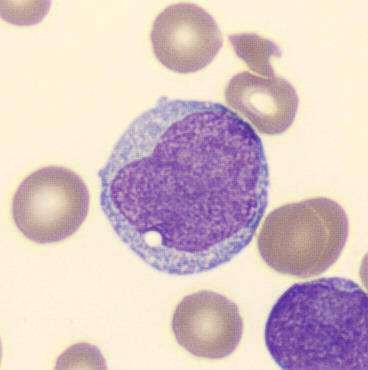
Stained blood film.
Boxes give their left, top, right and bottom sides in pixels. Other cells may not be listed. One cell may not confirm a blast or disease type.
left=95, top=94, right=274, bottom=278: monoblast
left=249, top=266, right=346, bottom=370: monoblast